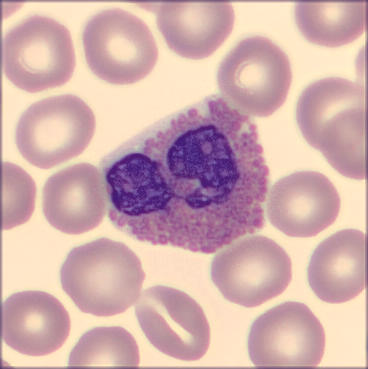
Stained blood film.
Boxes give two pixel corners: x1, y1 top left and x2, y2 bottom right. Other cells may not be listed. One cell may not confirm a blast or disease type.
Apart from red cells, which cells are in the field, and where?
Eosinophil: x1=98 y1=97 x2=270 y2=255